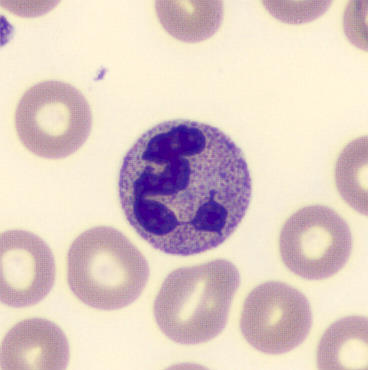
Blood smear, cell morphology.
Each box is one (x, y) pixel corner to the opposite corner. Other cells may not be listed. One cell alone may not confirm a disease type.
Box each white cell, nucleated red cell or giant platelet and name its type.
Neutrophil: (115, 116) to (256, 260)